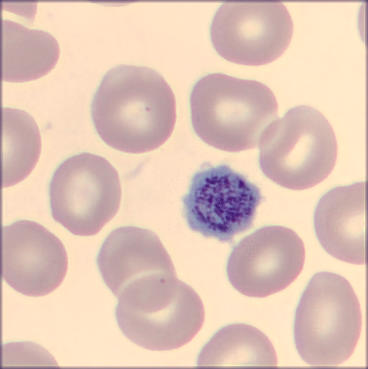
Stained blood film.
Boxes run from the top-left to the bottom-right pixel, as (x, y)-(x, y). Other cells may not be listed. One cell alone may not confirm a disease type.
Giant platelet: (180, 162)-(261, 240)